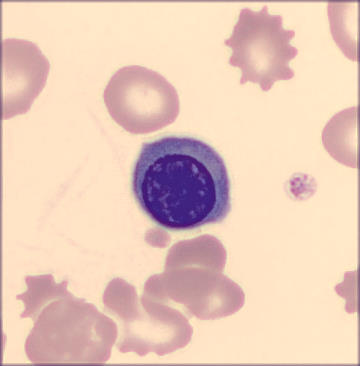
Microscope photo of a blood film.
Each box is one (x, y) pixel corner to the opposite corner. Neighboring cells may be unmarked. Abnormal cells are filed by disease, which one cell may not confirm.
Erythroblast: (130, 133) to (232, 231)